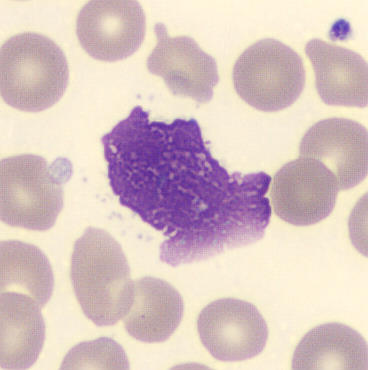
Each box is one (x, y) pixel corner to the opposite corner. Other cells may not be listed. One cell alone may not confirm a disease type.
Stained blood film.
Lysed cell: (98, 109) to (274, 267)